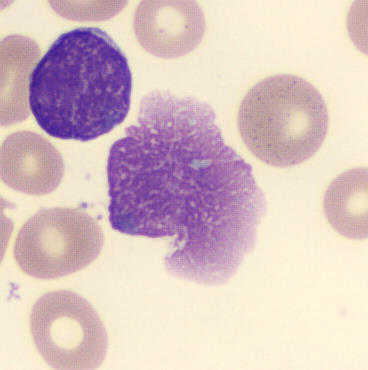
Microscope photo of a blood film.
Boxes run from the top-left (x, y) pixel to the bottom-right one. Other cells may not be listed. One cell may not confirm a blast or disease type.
Lymphocyte: (16, 19) to (135, 132)
Lysed cell: (103, 90) to (265, 287)